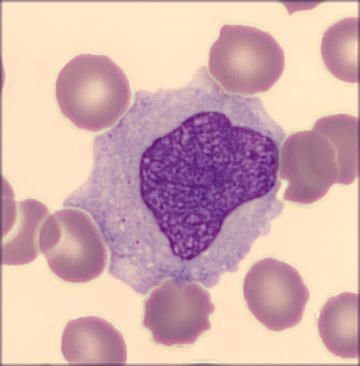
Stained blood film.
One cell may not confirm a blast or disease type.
Classified as a monocyte.